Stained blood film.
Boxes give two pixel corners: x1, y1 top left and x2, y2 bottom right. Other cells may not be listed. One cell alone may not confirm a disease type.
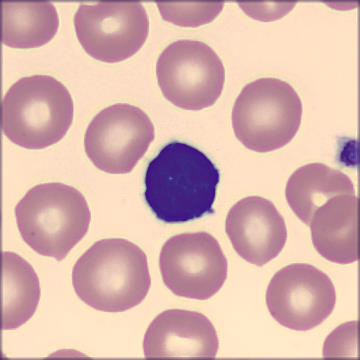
x1=141 y1=138 x2=222 y2=223: chronic lymphocytic leukemia cell